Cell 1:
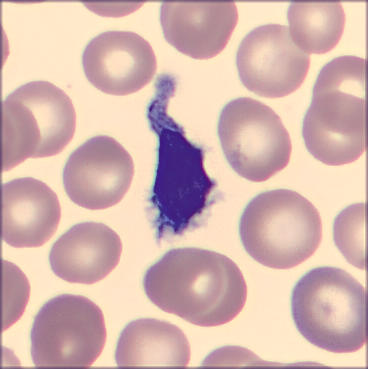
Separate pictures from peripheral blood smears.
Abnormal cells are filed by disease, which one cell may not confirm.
Lymphocyte.
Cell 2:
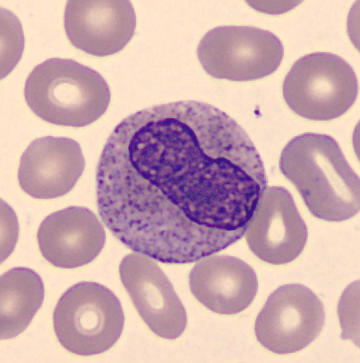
Metamyelocyte.